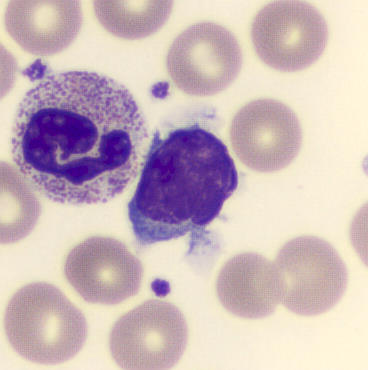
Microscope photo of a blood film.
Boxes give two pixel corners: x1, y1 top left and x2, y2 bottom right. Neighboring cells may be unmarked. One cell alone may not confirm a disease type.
Neutrophil: x1=10 y1=66 x2=148 y2=207
Lymphocyte: x1=126 y1=104 x2=240 y2=246